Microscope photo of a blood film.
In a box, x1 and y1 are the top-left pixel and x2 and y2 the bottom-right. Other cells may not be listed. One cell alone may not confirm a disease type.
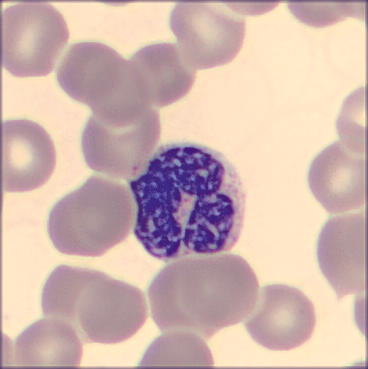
Neutrophil: x1=114 y1=122 x2=231 y2=244